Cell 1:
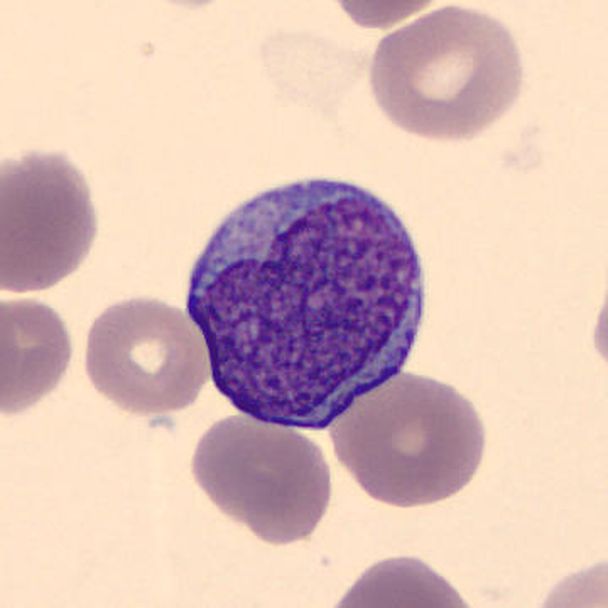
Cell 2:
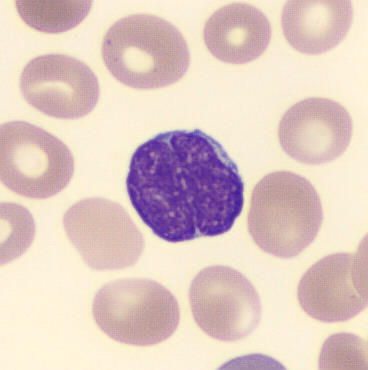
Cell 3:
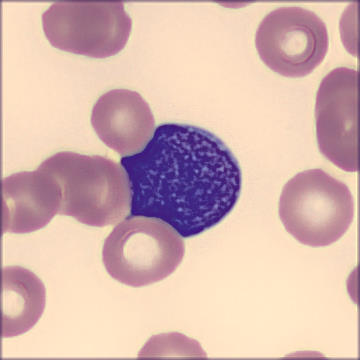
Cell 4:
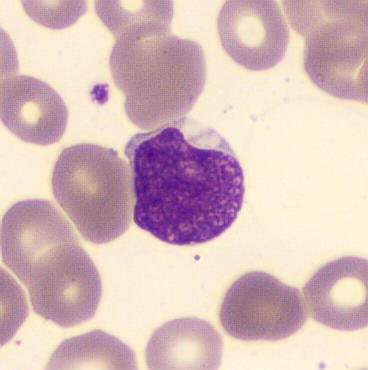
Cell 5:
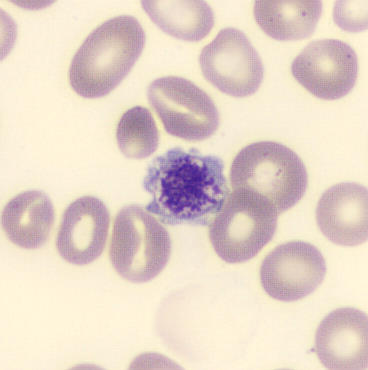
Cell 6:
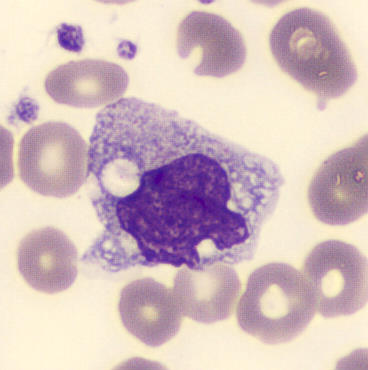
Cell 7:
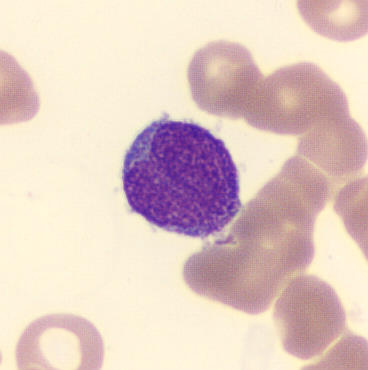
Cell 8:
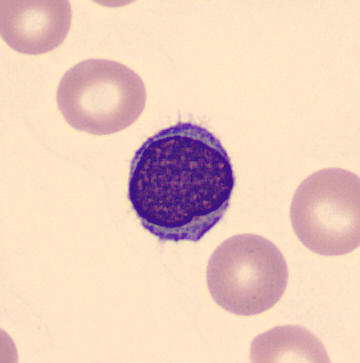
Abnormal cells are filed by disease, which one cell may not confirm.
Cells from blood smears; they may come from different patients.
Cell 1: myeloblast
Cell 2: mantle cell lymphoma cell
Cell 3: undifferentiated blast
Cell 4: myeloblast
Cell 5: giant platelet
Cell 6: monocyte
Cell 7: acute promyelocytic leukemia (AML-M3) cell
Cell 8: marginal zone lymphoma cell